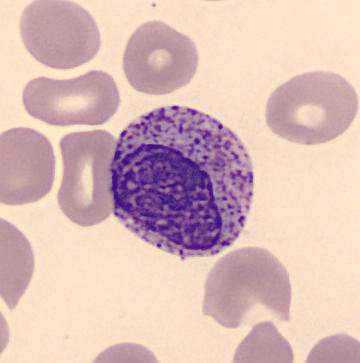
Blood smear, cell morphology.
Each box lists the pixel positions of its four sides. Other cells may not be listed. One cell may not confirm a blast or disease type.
Myelocyte: left=107, top=104, right=255, bottom=260